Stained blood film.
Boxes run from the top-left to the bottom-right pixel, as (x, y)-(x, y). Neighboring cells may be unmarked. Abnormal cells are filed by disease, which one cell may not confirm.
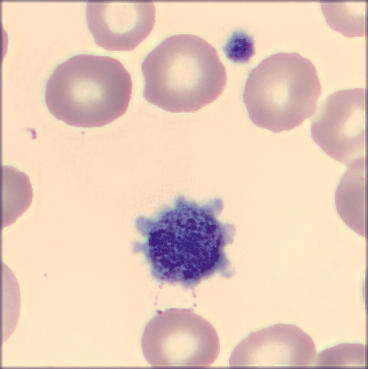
(131, 193)-(235, 288): giant platelet